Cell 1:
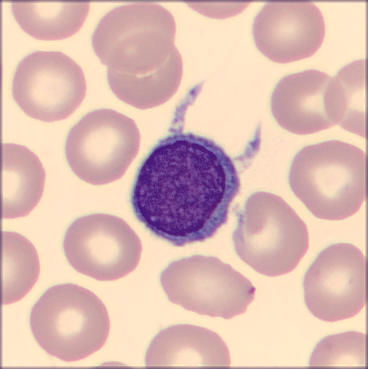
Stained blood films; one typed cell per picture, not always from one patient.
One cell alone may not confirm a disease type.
Lymphocyte.
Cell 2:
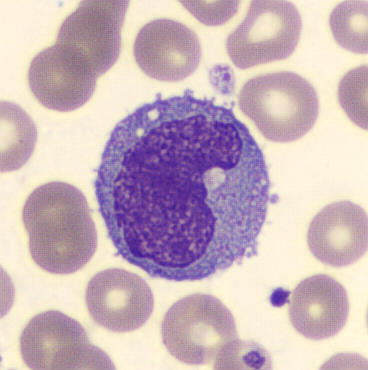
Monocyte.
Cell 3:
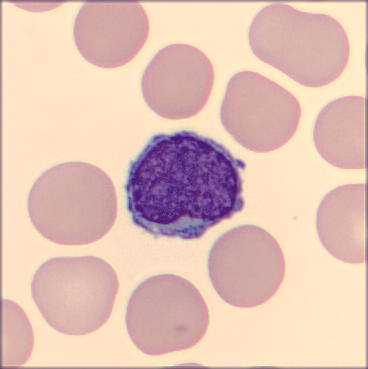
Lymphocyte.